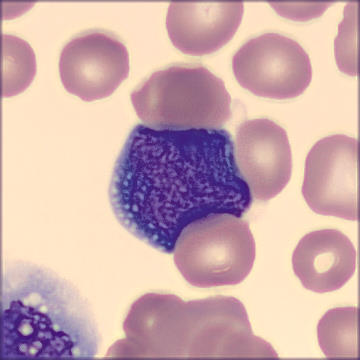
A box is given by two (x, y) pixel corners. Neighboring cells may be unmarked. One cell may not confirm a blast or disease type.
Microscope photo of a blood film.
Lymphoblast: (107, 118)-(250, 253)